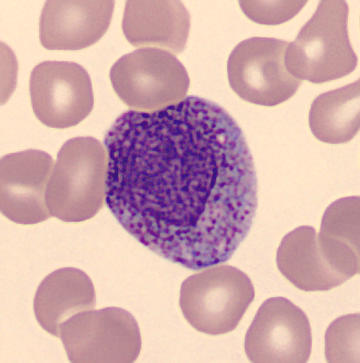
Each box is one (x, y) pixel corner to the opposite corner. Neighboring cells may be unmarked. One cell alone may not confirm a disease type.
Peripheral blood smear.
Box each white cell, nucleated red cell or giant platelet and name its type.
Promyelocyte: (100, 94) to (259, 271)